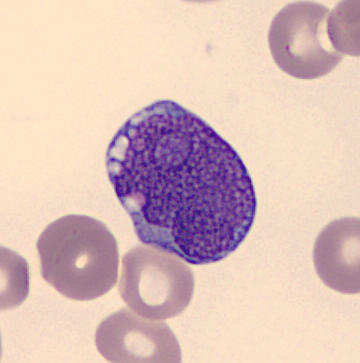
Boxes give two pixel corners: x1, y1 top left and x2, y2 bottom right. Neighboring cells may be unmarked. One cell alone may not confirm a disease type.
Peripheral blood smear.
x1=103 y1=99 x2=257 y2=266: myeloblast